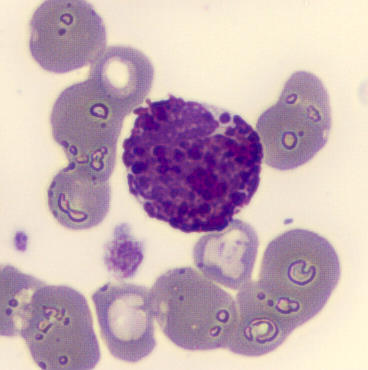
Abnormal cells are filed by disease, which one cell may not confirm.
Microscope photo of a blood film.
Classified as a basophil.